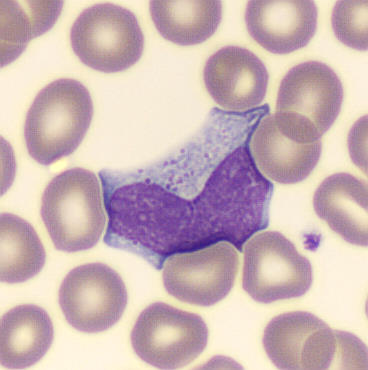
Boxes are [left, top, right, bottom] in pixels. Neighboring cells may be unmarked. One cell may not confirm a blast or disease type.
Stained blood film.
Large granular lymphocyte: [101, 104, 272, 271]